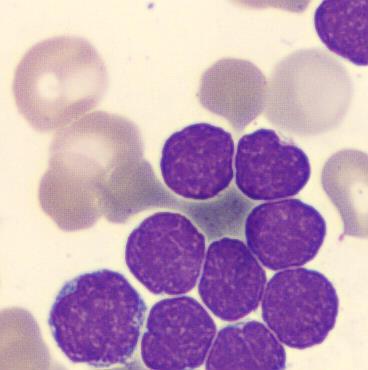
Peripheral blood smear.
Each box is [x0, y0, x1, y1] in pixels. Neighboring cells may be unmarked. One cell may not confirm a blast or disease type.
Follicular lymphoma cell: [17, 257, 138, 366]
Follicular lymphoma cell: [112, 198, 194, 285]
Follicular lymphoma cell: [144, 279, 209, 354]
Follicular lymphoma cell: [158, 121, 235, 200]
Follicular lymphoma cell: [199, 237, 266, 320]
Follicular lymphoma cell: [232, 127, 312, 201]
Follicular lymphoma cell: [236, 202, 311, 269]
Follicular lymphoma cell: [270, 270, 331, 335]
8 cells are marked: follicular lymphoma cell (8).